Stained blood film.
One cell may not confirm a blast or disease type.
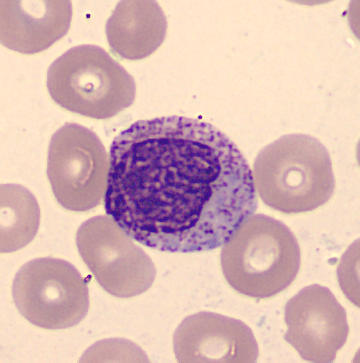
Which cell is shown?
This is a myelocyte.